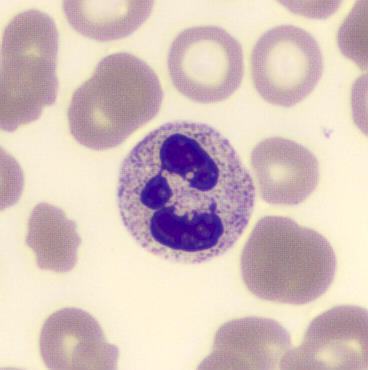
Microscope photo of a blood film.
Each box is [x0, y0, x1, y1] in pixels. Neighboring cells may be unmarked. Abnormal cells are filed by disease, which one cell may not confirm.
Neutrophil: [114, 118, 257, 267]